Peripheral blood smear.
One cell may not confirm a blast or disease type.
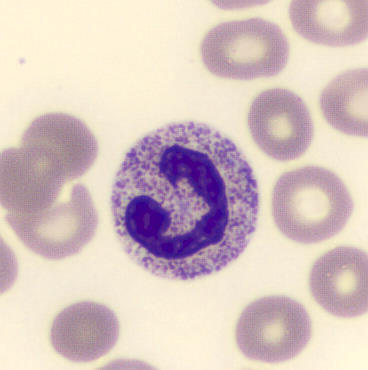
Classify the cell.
Neutrophil.